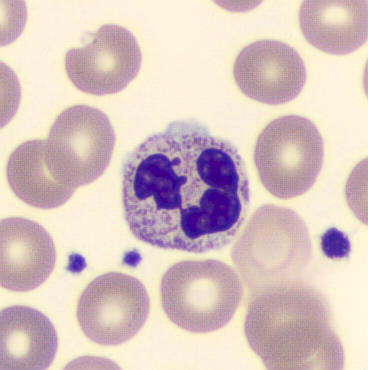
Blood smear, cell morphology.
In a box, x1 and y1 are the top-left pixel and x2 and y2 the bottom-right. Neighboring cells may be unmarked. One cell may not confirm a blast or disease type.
x1=118 y1=118 x2=251 y2=256: neutrophil